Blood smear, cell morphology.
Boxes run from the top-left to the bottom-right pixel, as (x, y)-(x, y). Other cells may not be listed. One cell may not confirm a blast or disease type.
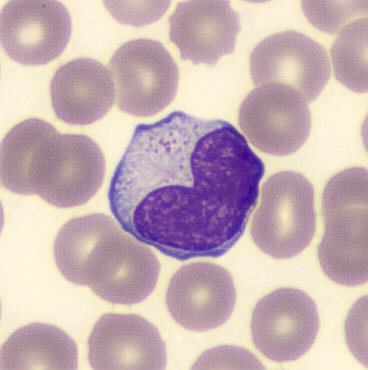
(107, 106)-(265, 260): large granular lymphocyte